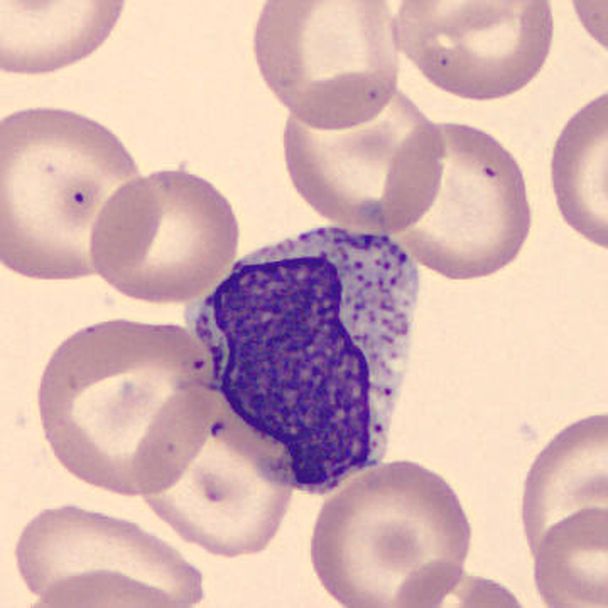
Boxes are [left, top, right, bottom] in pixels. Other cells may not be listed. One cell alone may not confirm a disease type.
Stained blood film.
[190, 224, 421, 495]: large granular lymphocyte